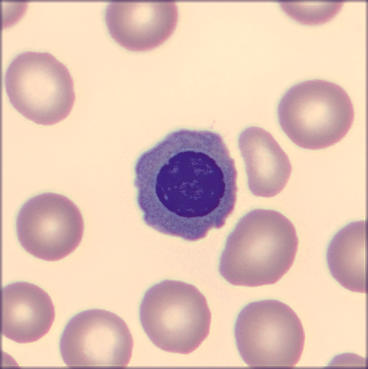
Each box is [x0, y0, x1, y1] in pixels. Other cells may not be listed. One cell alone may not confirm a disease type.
Peripheral blood smear.
[133, 126, 238, 240]: erythroblast